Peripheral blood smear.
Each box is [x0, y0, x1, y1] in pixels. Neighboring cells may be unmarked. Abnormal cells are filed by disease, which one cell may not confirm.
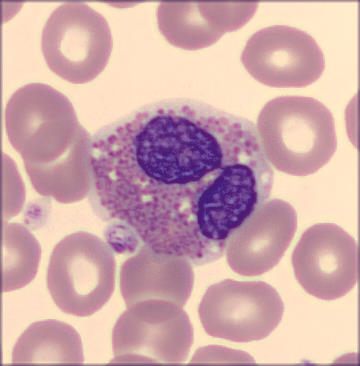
Eosinophil: [88, 96, 269, 264]